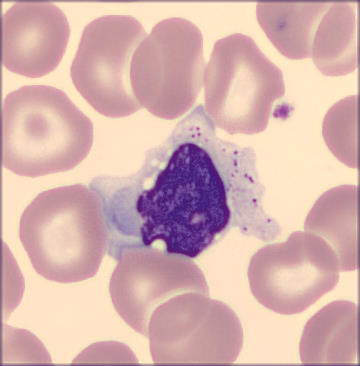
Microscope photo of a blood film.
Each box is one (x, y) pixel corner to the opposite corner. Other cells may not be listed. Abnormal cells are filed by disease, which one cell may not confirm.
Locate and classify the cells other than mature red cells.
Large granular lymphocyte: (110, 111) to (258, 260)